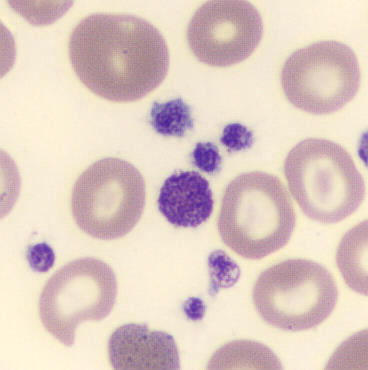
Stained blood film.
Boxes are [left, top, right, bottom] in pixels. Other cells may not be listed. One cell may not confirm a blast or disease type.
Giant platelet: [148, 163, 224, 210]